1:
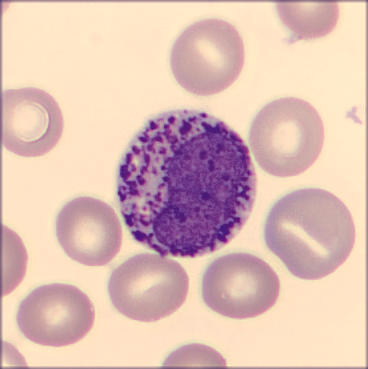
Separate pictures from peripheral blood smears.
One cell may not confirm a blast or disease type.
Basophil.
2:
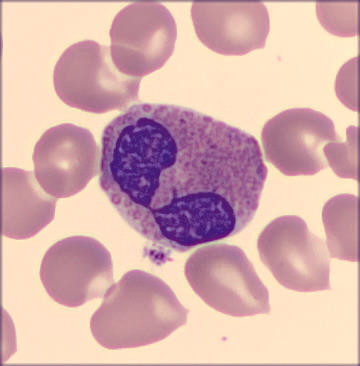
Eosinophil.
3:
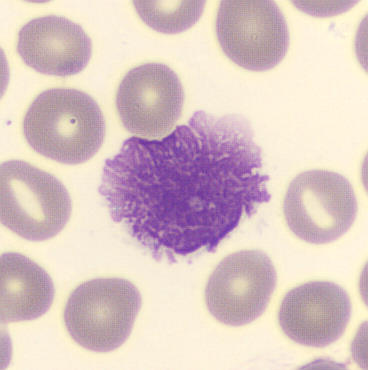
Lysed cell.
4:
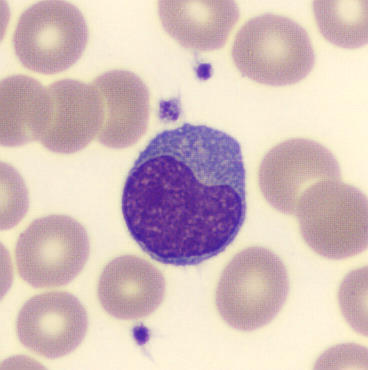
Hyperbasophilic/activated lymphocyte.
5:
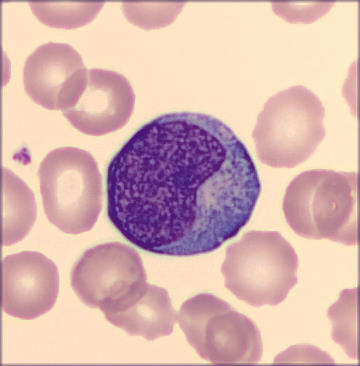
Hyperbasophilic/activated lymphocyte.
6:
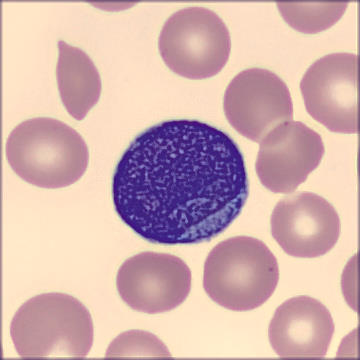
Myeloblast.
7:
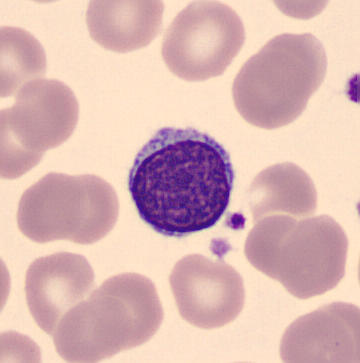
Marginal zone lymphoma cell.
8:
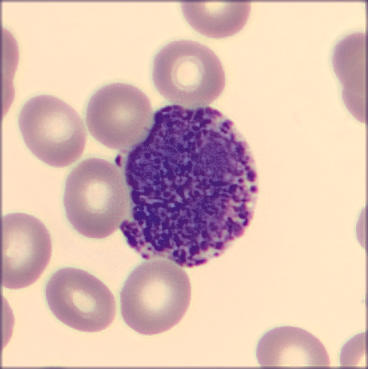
Basophil.